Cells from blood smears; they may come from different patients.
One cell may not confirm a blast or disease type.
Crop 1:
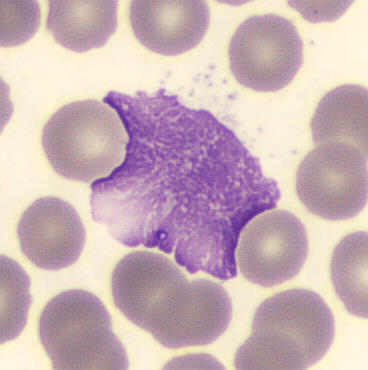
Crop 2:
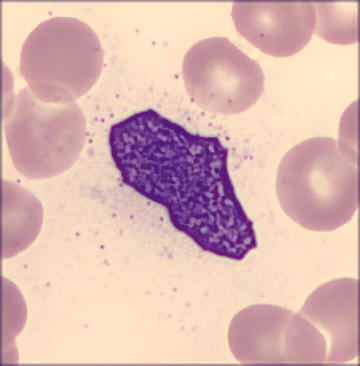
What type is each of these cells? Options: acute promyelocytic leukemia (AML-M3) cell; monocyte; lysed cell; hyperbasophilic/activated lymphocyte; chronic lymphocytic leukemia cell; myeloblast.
Crop 1: lysed cell
Crop 2: lysed cell